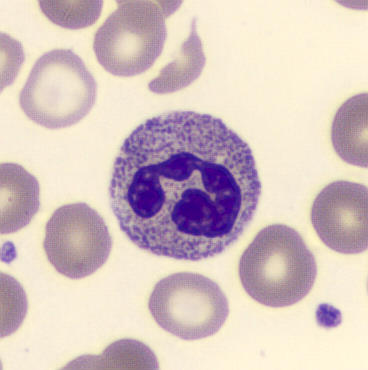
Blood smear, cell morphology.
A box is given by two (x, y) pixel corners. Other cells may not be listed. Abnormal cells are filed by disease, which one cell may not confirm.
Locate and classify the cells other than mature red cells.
Neutrophil: (107, 106)-(264, 260)